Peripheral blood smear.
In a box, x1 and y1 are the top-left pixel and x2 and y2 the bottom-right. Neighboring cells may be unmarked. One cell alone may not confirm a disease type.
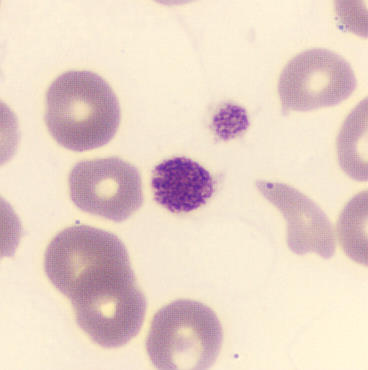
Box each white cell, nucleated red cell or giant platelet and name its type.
Giant platelet: x1=148 y1=155 x2=216 y2=216